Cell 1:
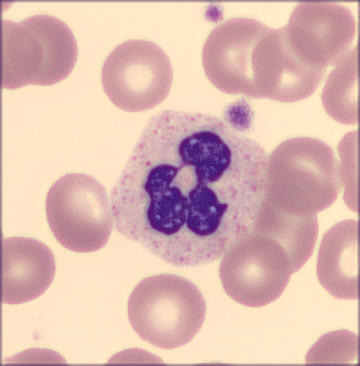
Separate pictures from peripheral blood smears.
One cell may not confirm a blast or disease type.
Neutrophil.
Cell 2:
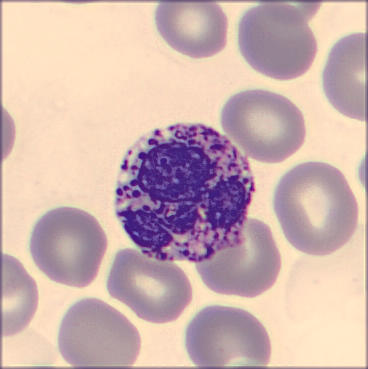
Basophil.
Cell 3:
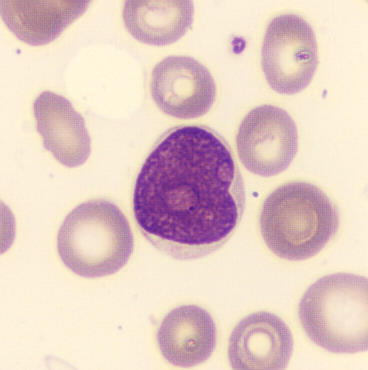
Lymphoblast.
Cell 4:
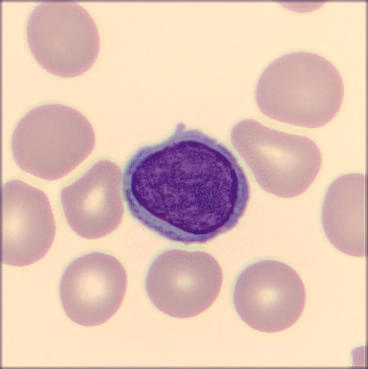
Chronic lymphocytic leukemia cell.
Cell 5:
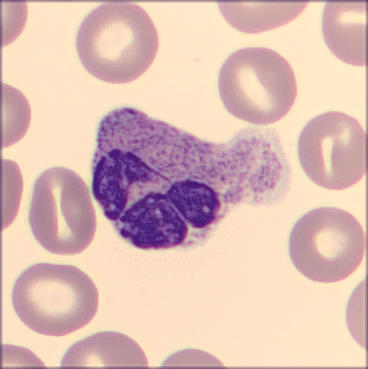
Neutrophil.
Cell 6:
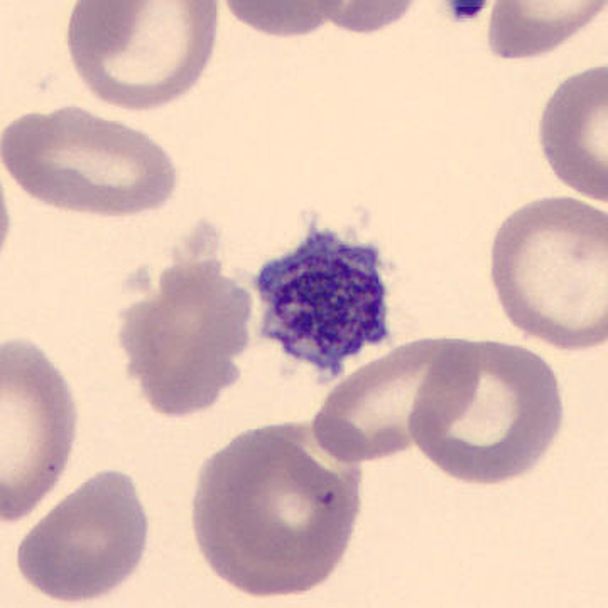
Giant platelet.